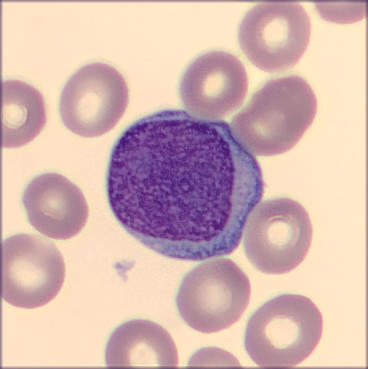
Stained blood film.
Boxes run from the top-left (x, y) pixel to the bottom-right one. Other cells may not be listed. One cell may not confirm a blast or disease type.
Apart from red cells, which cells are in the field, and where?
Myeloblast: (104, 106) to (262, 260)